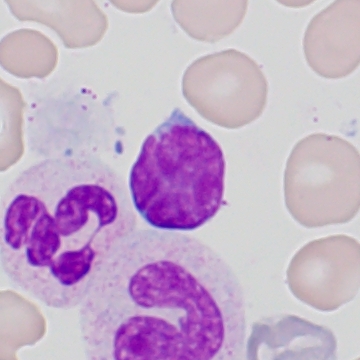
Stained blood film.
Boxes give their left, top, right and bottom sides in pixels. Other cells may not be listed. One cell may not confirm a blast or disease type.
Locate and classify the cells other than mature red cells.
3 cells are marked: neutrophil (2) and follicular lymphoma cell (1).
Neutrophil: left=0, top=147, right=115, bottom=301
Neutrophil: left=88, top=239, right=247, bottom=341
Follicular lymphoma cell: left=125, top=105, right=230, bottom=234